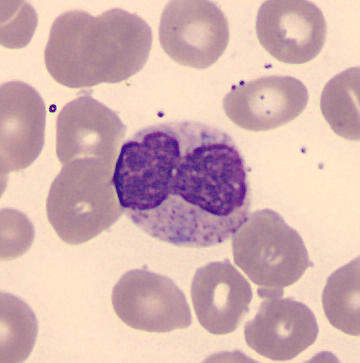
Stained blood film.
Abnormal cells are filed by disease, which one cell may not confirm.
Classified as a metamyelocyte.